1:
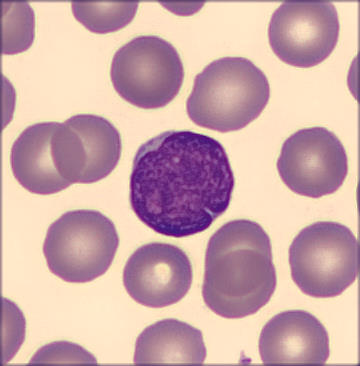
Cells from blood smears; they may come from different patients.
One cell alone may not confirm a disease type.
Follicular lymphoma cell.
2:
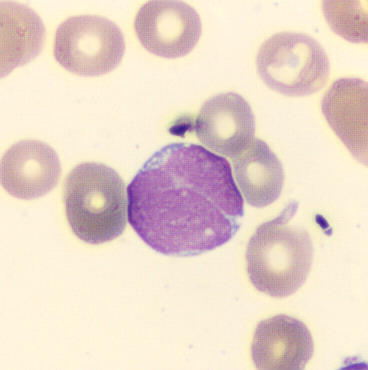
Lymphoblast.
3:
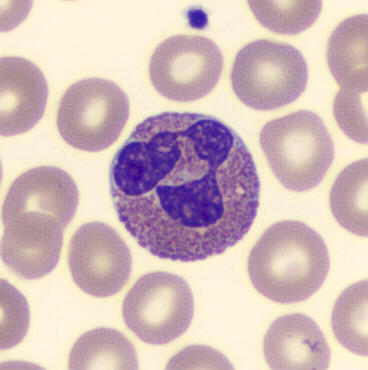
Eosinophil.